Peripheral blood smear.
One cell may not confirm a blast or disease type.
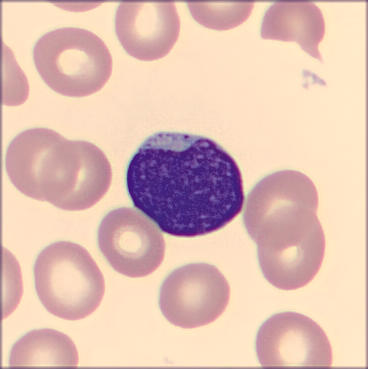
Lymphoblast.